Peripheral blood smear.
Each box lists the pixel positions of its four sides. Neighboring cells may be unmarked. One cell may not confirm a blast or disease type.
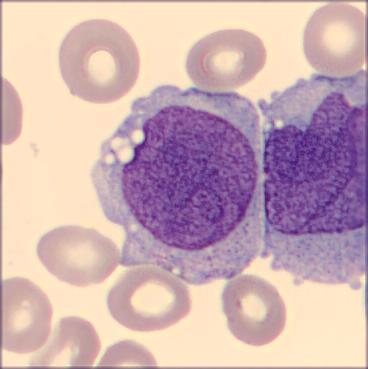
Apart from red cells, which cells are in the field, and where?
Monoblast: left=91, top=82, right=264, bottom=286
Monoblast: left=259, top=65, right=366, bottom=292